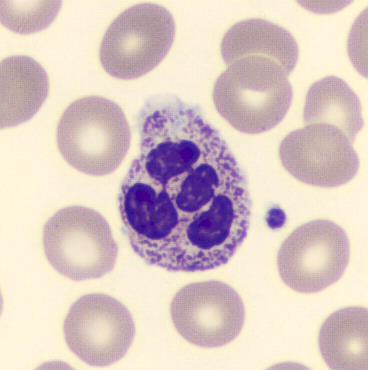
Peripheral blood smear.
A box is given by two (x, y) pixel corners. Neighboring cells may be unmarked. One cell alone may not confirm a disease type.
Neutrophil: (115, 99)-(255, 275)